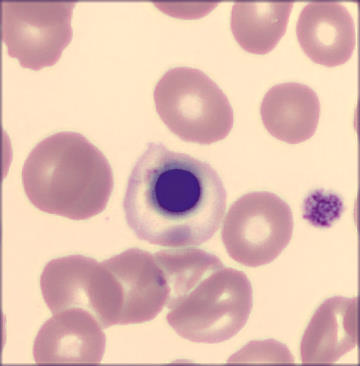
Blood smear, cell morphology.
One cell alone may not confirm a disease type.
Classified as an erythroblast.